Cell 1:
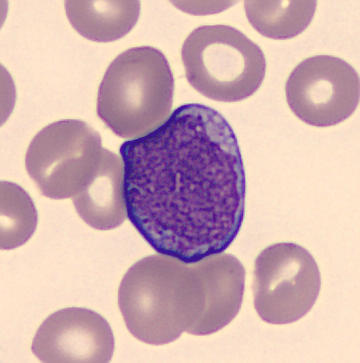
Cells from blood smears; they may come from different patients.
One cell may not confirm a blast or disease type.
Lymphoblast.
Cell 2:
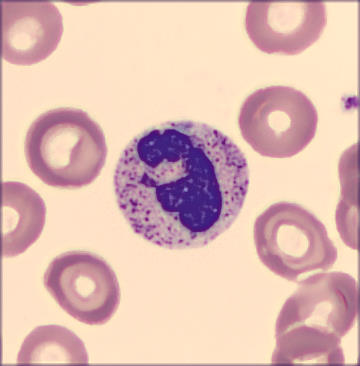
Neutrophil.
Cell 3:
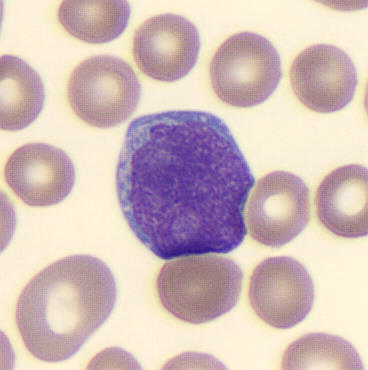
Myeloblast.
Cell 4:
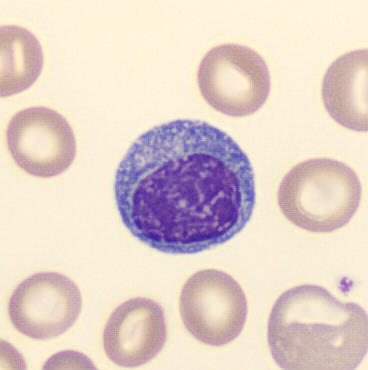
Hyperbasophilic/activated lymphocyte.